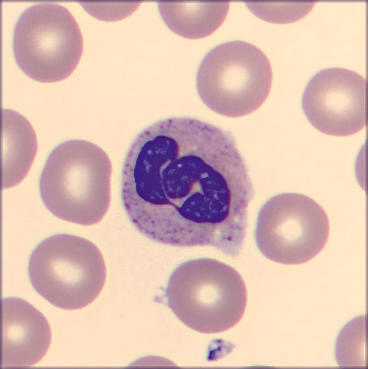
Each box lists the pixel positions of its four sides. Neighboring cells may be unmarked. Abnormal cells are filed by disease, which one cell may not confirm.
Stained blood film.
left=119, top=115, right=253, bottom=257: neutrophil